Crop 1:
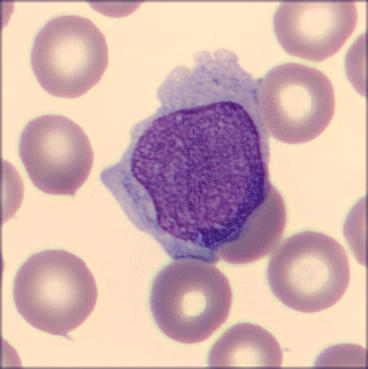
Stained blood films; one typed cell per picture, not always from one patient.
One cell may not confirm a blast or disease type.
Monoblast.
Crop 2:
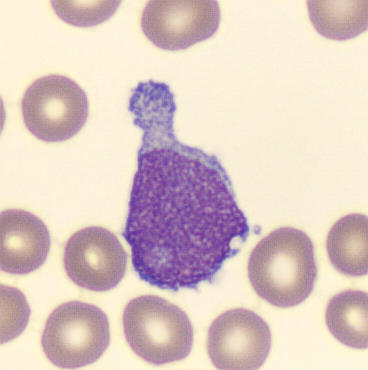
Undifferentiated blast.